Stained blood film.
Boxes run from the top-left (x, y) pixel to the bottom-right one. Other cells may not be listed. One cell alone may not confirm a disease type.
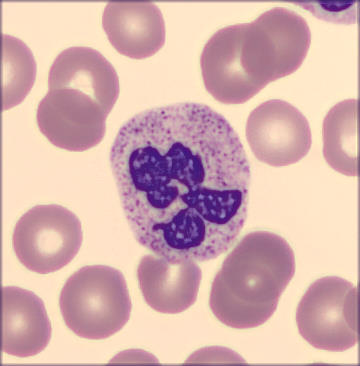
(109, 99) to (252, 263): neutrophil